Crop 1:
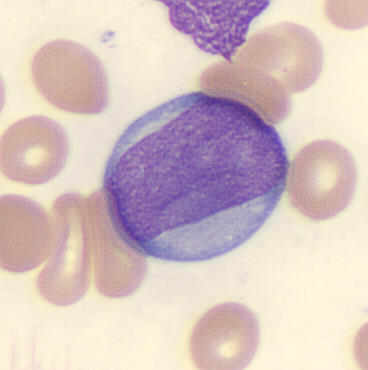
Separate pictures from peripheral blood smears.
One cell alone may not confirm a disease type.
Myeloblast.
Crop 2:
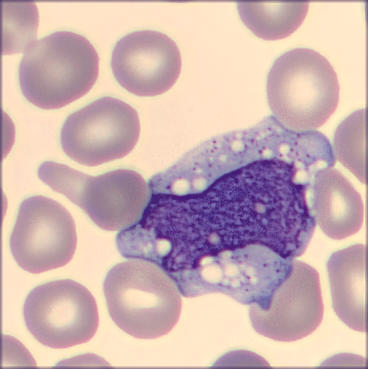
Monocyte.
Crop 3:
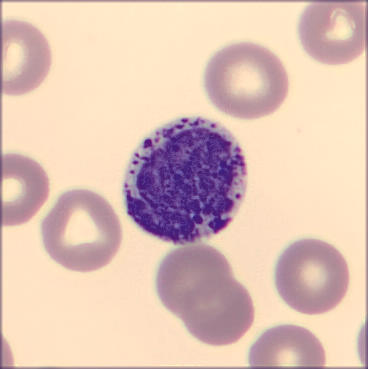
Basophil.